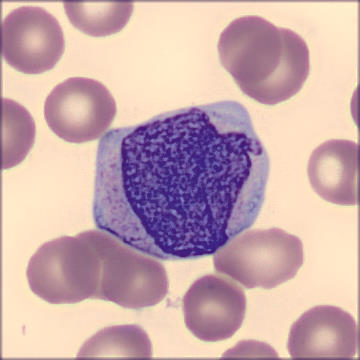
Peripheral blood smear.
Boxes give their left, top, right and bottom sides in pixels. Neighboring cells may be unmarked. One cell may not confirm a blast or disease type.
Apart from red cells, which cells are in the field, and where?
Acute promyelocytic leukemia (AML-M3) cell: left=91, top=100, right=271, bottom=261